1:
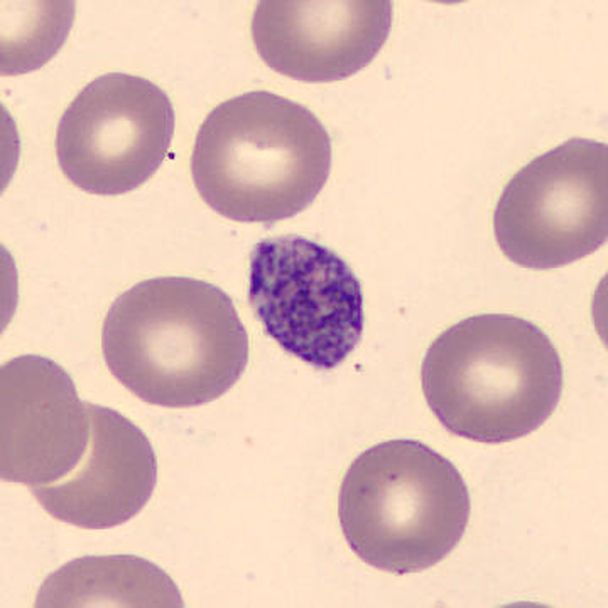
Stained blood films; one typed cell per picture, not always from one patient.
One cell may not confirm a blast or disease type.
Giant platelet.
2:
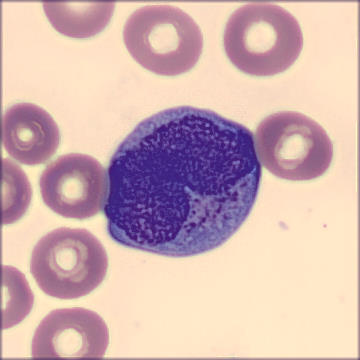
Acute promyelocytic leukemia (AML-M3) cell.
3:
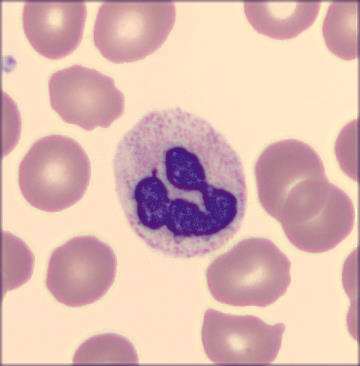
Neutrophil.